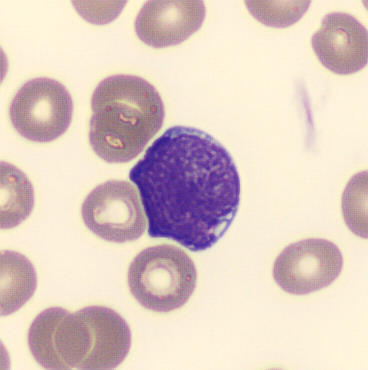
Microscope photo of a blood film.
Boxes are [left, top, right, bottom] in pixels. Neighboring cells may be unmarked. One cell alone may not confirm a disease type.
Lymphoblast: [129, 122, 244, 254]